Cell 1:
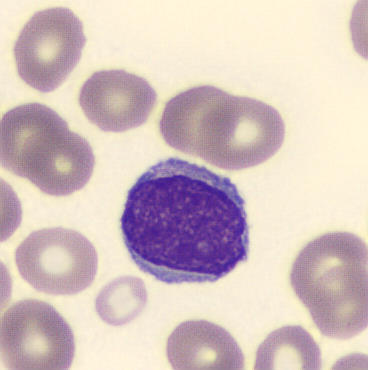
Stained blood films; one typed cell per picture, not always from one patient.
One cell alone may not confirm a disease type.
Undifferentiated blast.
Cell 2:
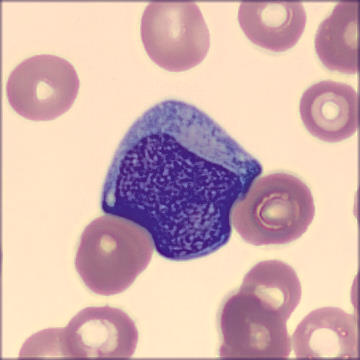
Undifferentiated blast.